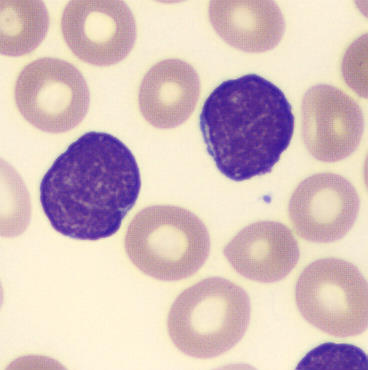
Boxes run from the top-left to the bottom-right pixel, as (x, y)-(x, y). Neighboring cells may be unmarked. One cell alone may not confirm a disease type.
Stained blood film.
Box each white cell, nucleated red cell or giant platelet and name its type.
Mantle cell lymphoma cell: (39, 129)-(141, 241)
Mantle cell lymphoma cell: (198, 69)-(296, 182)